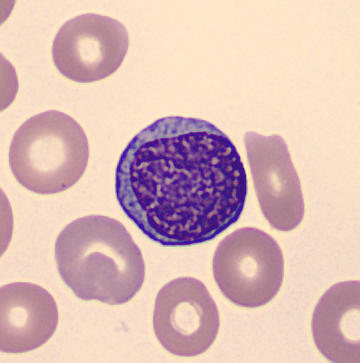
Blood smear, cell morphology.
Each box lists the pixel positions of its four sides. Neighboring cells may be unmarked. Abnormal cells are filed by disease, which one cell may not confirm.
Monoblast: left=113, top=113, right=249, bottom=247